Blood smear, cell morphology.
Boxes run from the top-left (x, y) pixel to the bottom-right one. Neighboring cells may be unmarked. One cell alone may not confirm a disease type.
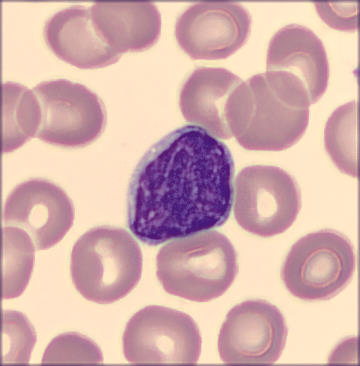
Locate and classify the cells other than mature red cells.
Chronic lymphocytic leukemia cell: (125, 123) to (235, 246)